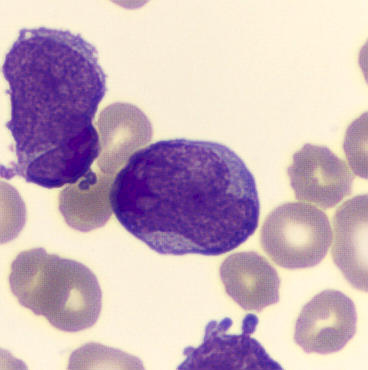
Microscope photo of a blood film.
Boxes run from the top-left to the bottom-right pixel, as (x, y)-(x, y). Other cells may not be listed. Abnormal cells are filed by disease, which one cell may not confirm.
Acute promyelocytic leukemia (AML-M3) cell: (6, 22)-(113, 181)
Acute promyelocytic leukemia (AML-M3) cell: (109, 134)-(263, 259)